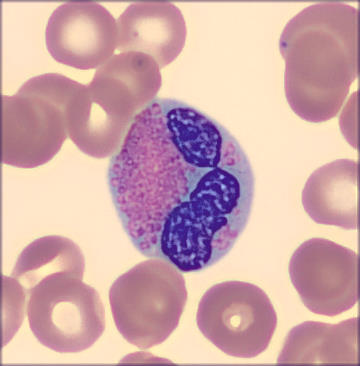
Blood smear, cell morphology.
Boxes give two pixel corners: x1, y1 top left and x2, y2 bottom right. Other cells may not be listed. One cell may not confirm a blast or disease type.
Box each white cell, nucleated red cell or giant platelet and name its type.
Eosinophil: x1=104 y1=98 x2=256 y2=274